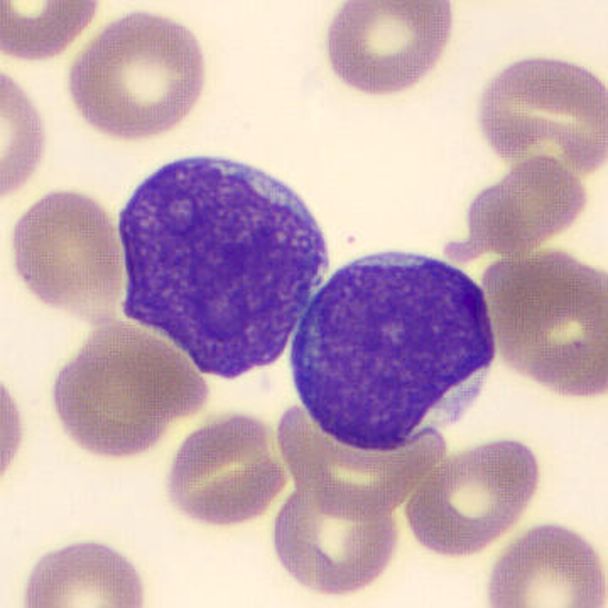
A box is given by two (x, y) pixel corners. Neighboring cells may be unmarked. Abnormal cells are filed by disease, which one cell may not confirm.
Stained blood film.
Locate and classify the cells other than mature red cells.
Myeloblast: (112, 148)-(328, 377)
Myeloblast: (291, 249)-(495, 453)